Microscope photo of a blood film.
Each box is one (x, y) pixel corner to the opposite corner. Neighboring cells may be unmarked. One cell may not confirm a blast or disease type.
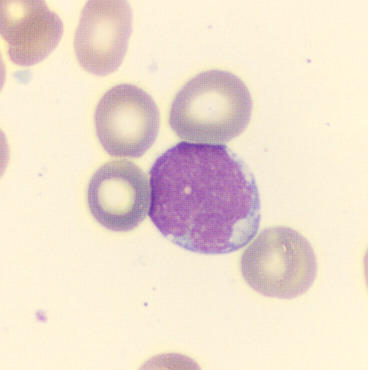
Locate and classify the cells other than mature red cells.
Lymphoblast: (146, 136) to (263, 258)